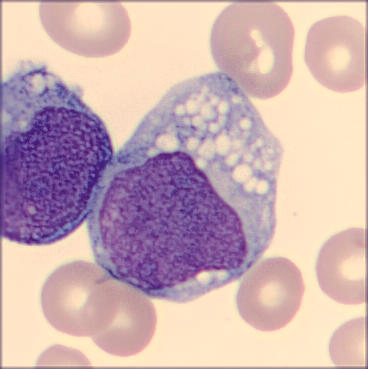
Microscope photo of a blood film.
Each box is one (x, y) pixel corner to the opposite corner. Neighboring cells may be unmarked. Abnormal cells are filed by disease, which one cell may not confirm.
Monoblast: (1, 75) to (88, 254)
Monoblast: (90, 62) to (284, 308)